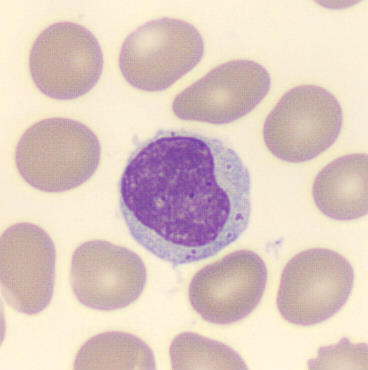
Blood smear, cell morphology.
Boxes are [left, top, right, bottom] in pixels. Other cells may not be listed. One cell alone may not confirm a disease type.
Large granular lymphocyte: [114, 125, 253, 267]